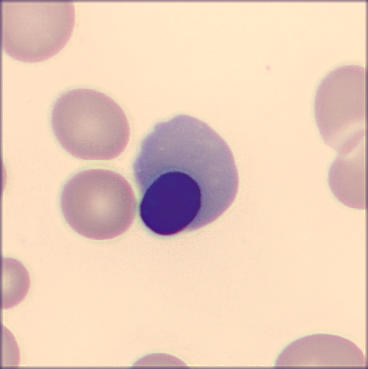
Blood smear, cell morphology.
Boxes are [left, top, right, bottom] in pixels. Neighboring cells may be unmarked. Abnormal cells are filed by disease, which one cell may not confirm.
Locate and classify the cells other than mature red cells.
Erythroblast: [133, 115, 239, 237]